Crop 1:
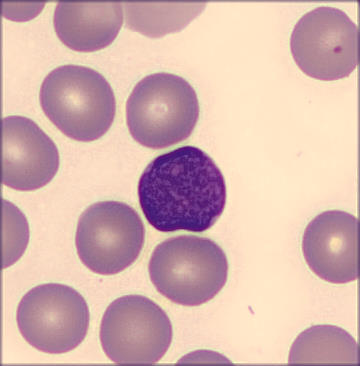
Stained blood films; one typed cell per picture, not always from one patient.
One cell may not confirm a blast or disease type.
Follicular lymphoma cell.
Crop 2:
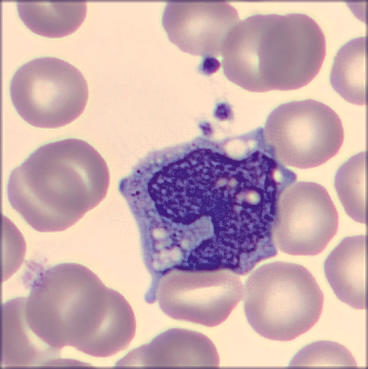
Monocyte.
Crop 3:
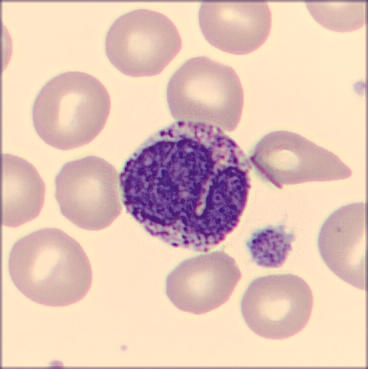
Basophil.